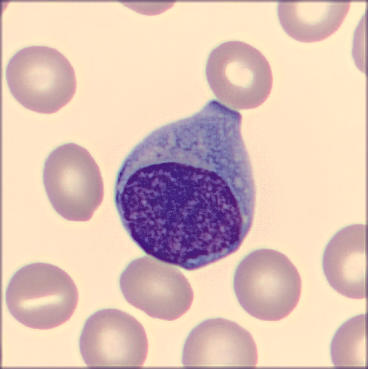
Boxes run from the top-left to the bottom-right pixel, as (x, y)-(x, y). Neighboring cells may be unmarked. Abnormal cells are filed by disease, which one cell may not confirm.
Blood smear, cell morphology.
Chronic lymphocytic leukemia cell: (111, 101)-(258, 272)